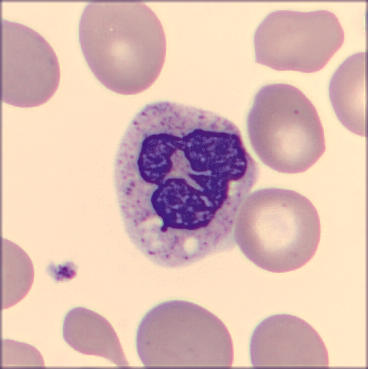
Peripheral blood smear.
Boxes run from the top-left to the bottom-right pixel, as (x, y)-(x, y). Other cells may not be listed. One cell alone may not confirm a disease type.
Neutrophil: (113, 100)-(257, 269)